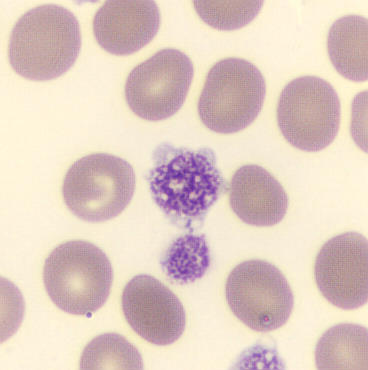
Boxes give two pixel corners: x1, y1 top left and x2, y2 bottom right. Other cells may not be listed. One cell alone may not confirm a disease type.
Stained blood film.
Giant platelet: x1=147 y1=141 x2=223 y2=233